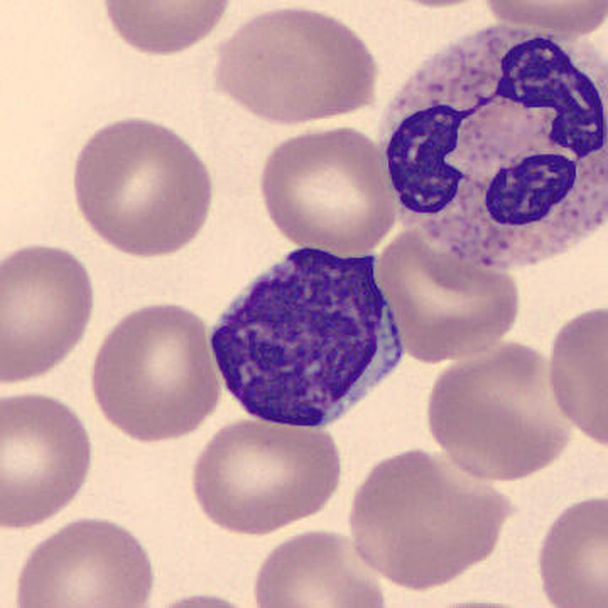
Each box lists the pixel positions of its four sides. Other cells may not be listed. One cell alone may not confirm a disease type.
Stained blood film.
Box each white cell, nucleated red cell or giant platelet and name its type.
Chronic lymphocytic leukemia cell: left=208, top=246, right=404, bottom=427
Neutrophil: left=378, top=21, right=608, bottom=272